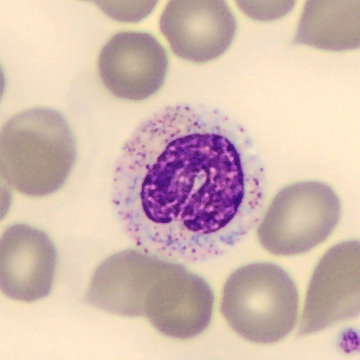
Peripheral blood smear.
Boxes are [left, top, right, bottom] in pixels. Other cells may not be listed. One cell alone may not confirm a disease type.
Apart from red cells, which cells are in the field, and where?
Neutrophil: [107, 101, 269, 265]